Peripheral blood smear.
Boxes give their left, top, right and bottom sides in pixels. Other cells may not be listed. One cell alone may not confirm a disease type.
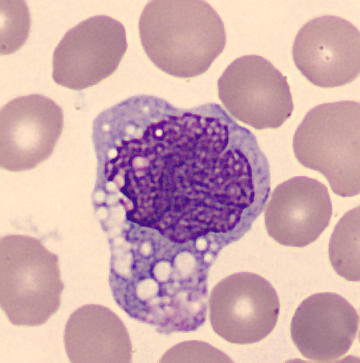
Monoblast: left=89, top=91, right=268, bottom=334